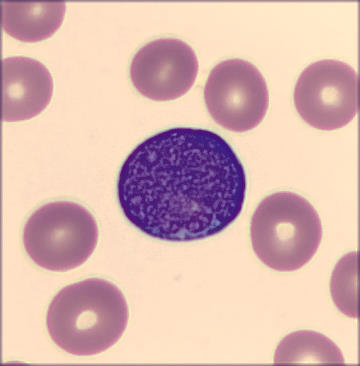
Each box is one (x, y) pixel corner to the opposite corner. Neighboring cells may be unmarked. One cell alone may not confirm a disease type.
Microscope photo of a blood film.
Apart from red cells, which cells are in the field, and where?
Lymphoblast: (114, 123) to (248, 244)